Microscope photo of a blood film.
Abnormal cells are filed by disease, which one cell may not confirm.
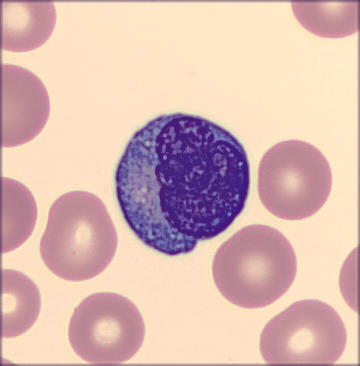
The cell is a hyperbasophilic/activated lymphocyte.